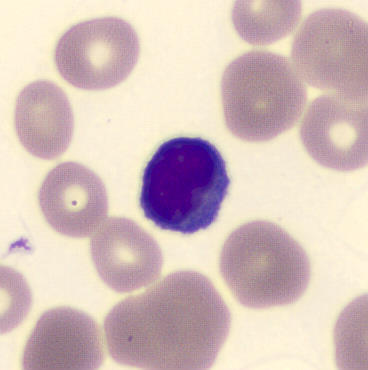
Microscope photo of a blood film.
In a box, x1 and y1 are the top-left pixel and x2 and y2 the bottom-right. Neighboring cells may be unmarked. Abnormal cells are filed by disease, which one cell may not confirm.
Lymphocyte: x1=137 y1=132 x2=231 y2=236